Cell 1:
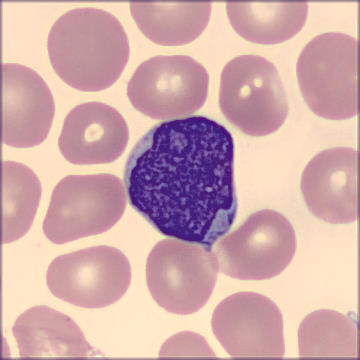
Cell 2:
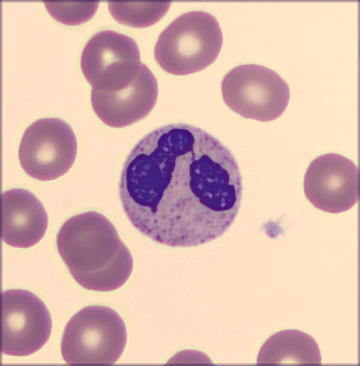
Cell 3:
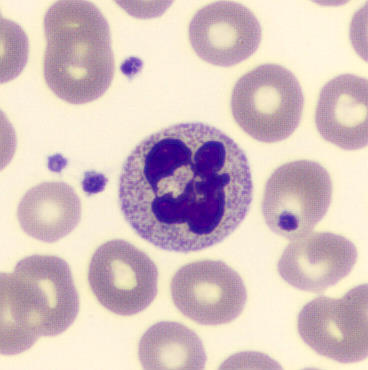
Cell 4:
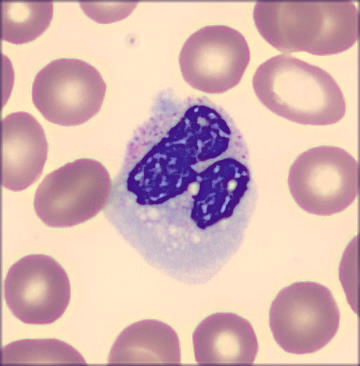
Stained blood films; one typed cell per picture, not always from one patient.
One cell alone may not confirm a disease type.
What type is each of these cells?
Cell 1: undifferentiated blast
Cell 2: neutrophil
Cell 3: neutrophil
Cell 4: neutrophil